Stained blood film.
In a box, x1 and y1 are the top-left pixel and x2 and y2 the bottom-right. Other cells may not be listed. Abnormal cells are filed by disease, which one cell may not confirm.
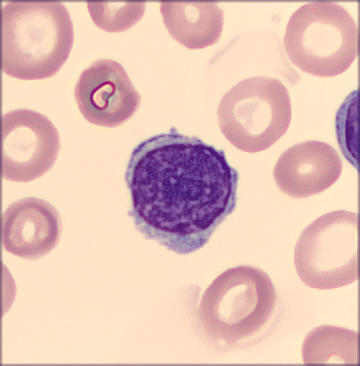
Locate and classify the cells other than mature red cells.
Chronic lymphocytic leukemia cell: x1=124 y1=126 x2=238 y2=255